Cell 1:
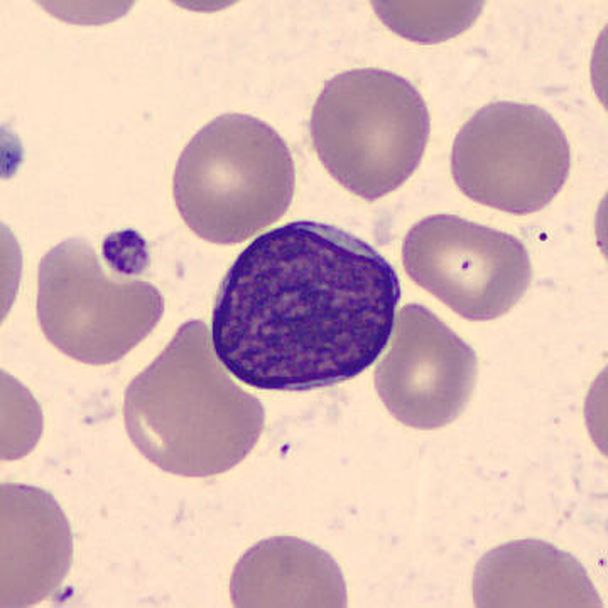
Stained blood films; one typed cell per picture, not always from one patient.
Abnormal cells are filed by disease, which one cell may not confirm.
Lymphocyte.
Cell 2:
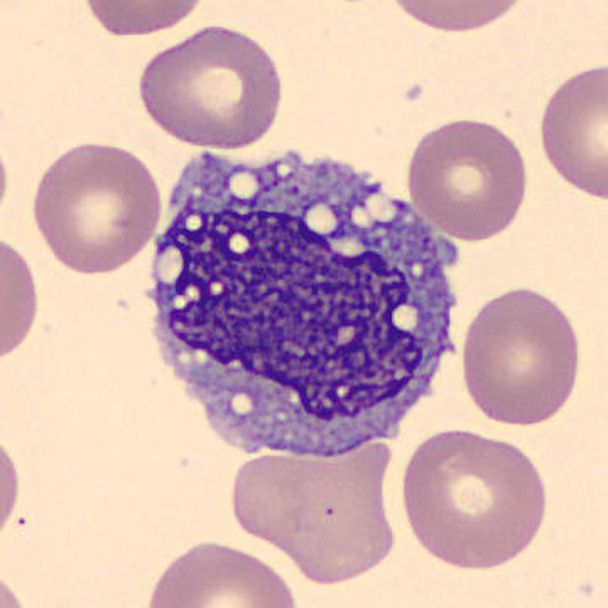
Monoblast.
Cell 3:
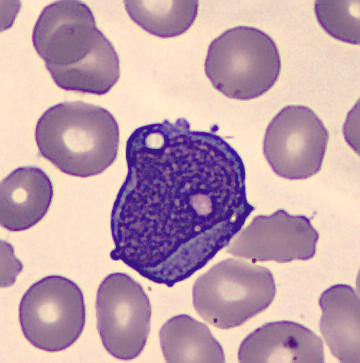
Myeloblast.
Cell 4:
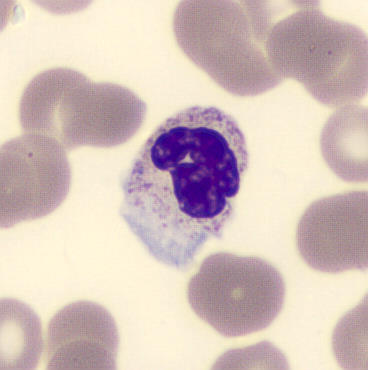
Neutrophil.
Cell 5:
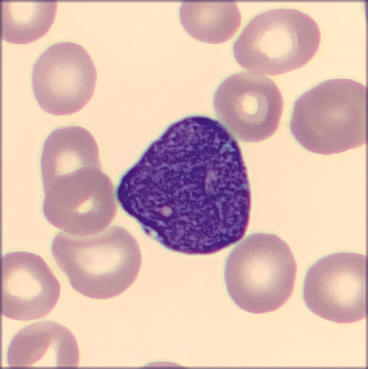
Lymphoblast.
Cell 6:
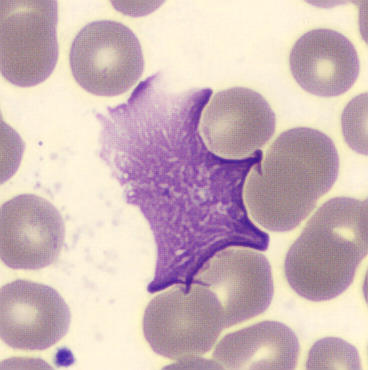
Lysed cell.